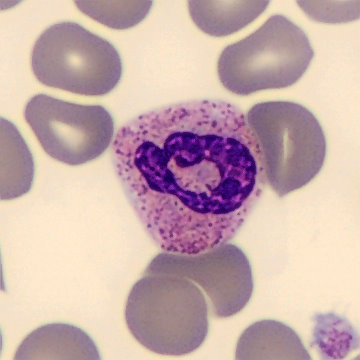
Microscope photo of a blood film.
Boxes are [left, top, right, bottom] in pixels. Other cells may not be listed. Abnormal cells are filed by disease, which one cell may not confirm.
Neutrophil: [111, 96, 266, 256]